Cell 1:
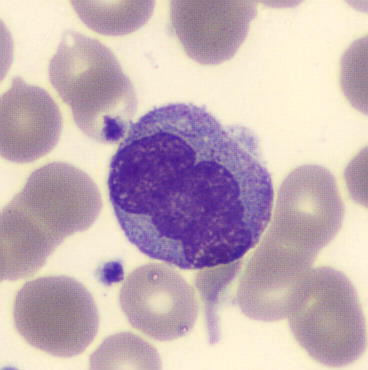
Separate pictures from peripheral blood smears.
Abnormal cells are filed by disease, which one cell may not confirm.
Monocyte.
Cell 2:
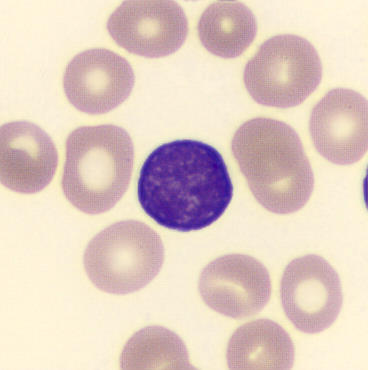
Lymphocyte.
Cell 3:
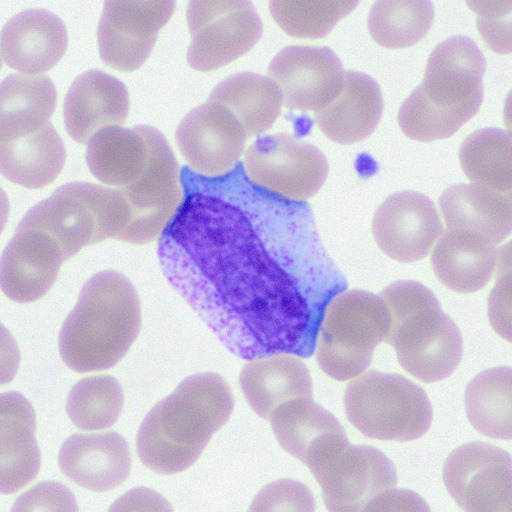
Promyelocyte.
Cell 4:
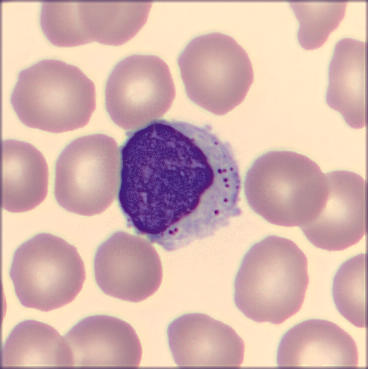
Large granular lymphocyte.
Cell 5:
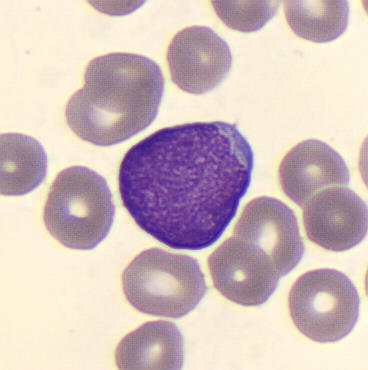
Myeloblast.
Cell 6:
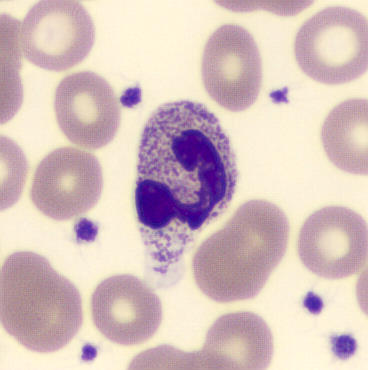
Neutrophil.